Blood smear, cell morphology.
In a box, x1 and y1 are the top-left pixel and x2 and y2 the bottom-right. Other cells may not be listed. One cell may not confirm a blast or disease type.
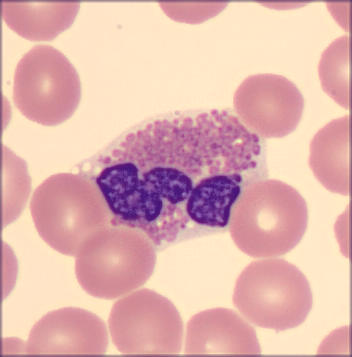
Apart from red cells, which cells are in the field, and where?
Eosinophil: x1=91 y1=103 x2=263 y2=250